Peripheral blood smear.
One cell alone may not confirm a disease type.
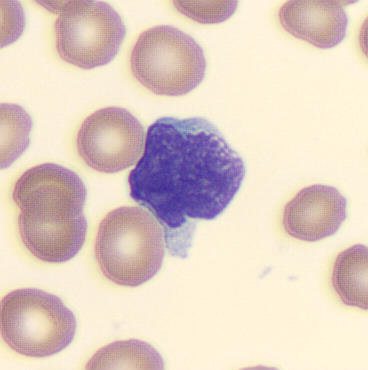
Lymphoblast.